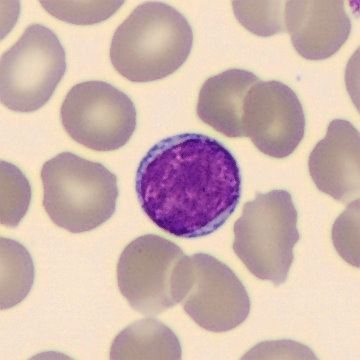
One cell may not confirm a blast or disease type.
Blood smear, cell morphology.
Classified as a chronic lymphocytic leukemia cell.